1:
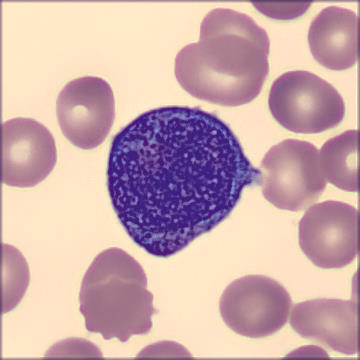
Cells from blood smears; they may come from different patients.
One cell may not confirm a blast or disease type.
Acute promyelocytic leukemia (AML-M3) cell.
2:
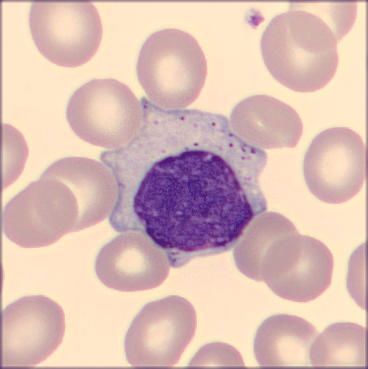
Large granular lymphocyte.
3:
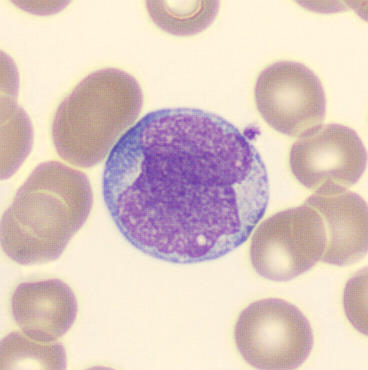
Monoblast.
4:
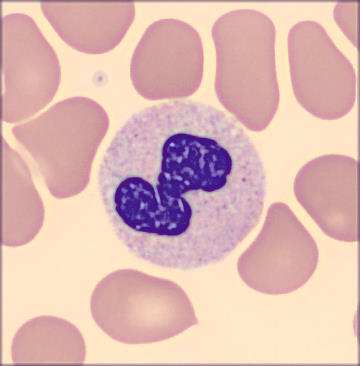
Neutrophil.
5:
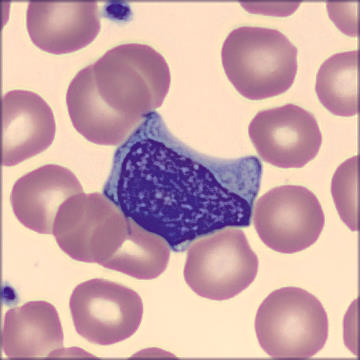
Chronic lymphocytic leukemia cell.
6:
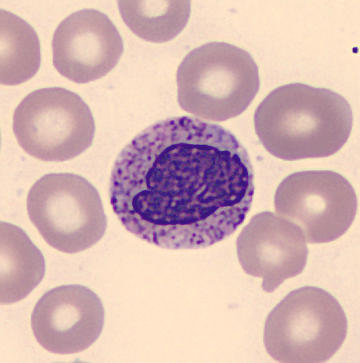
Metamyelocyte.
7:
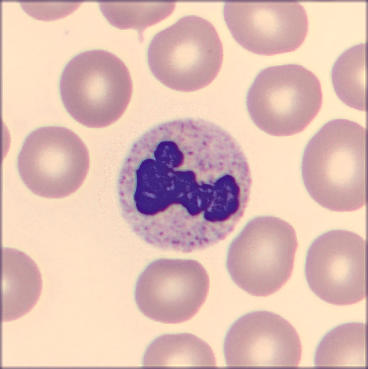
Neutrophil.
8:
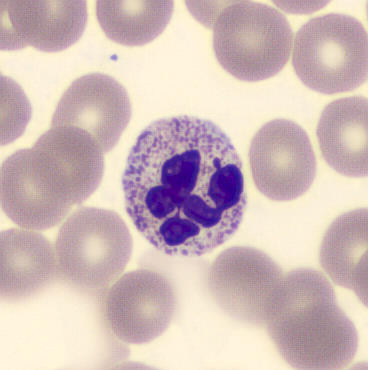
Neutrophil.